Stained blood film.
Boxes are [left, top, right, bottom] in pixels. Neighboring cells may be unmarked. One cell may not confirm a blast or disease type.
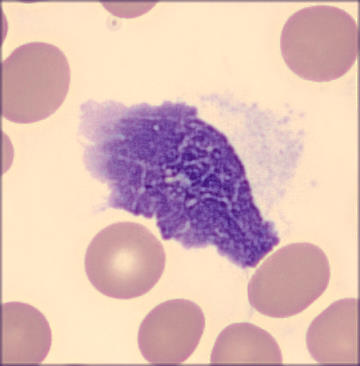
[83, 97, 299, 270]: lysed cell